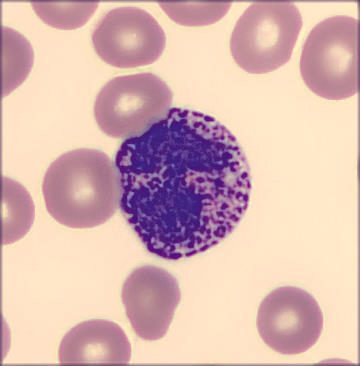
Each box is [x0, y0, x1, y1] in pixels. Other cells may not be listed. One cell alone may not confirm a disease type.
Stained blood film.
Basophil: [111, 106, 253, 261]